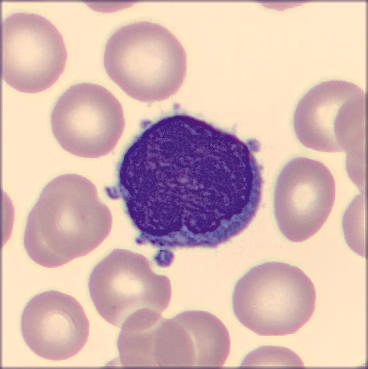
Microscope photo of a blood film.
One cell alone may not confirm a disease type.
The cell is a Sézary cell.